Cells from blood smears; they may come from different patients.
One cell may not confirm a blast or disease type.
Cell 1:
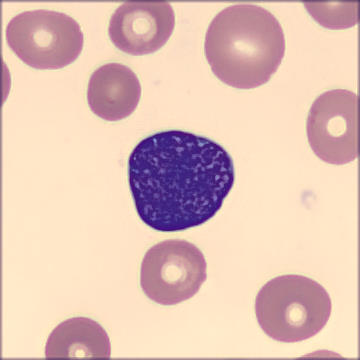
Lymphoblast.
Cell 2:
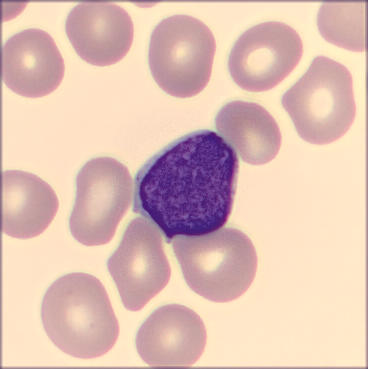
Chronic lymphocytic leukemia cell.
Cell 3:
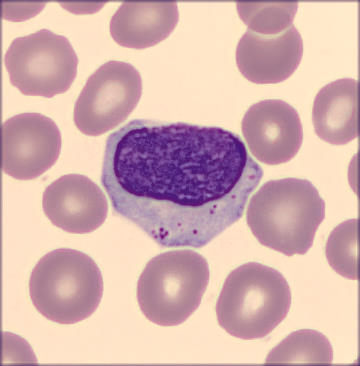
Large granular lymphocyte.